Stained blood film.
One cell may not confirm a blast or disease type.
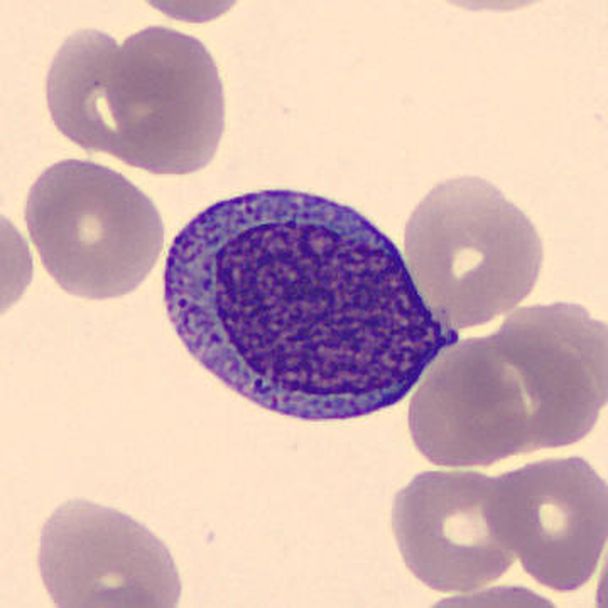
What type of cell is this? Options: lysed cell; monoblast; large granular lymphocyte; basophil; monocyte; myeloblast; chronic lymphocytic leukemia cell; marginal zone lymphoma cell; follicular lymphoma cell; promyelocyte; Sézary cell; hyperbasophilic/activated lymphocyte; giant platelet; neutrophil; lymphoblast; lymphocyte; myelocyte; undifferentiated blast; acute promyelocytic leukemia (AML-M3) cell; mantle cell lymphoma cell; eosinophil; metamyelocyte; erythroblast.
This is a myelocyte.